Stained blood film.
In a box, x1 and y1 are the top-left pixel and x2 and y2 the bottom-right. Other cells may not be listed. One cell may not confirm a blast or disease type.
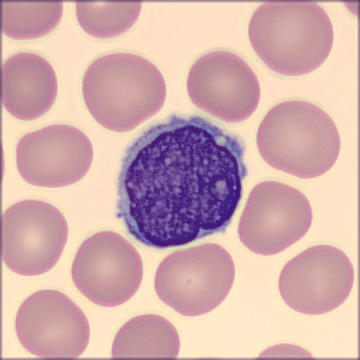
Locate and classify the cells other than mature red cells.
Chronic lymphocytic leukemia cell: x1=114 y1=113 x2=248 y2=251